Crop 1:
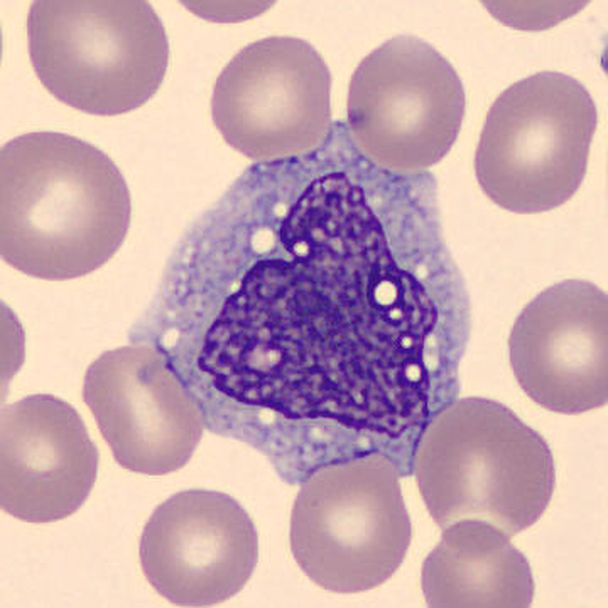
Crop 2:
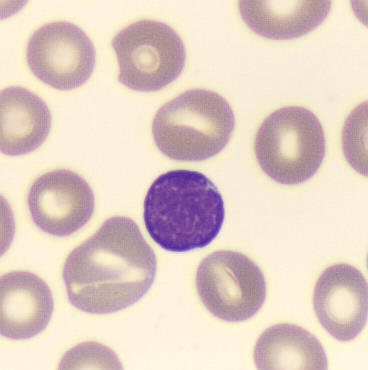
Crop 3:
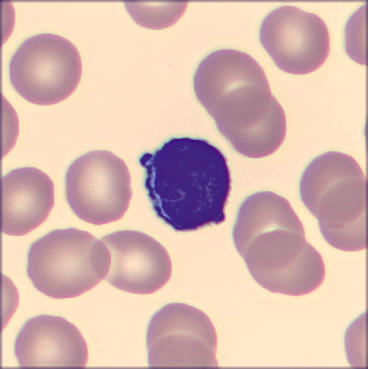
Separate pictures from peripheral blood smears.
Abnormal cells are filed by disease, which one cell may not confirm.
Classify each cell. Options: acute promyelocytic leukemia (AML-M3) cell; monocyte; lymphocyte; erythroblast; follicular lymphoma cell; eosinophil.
Crop 1: monocyte
Crop 2: follicular lymphoma cell
Crop 3: lymphocyte